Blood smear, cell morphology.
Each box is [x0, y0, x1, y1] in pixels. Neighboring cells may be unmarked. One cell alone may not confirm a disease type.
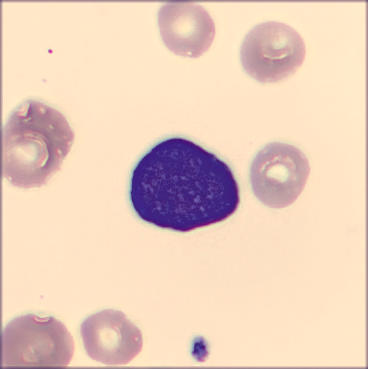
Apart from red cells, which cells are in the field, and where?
Lymphoblast: [127, 133, 240, 234]